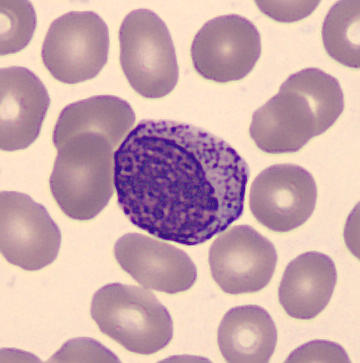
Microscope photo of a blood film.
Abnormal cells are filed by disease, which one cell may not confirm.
Classified as a myelocyte.